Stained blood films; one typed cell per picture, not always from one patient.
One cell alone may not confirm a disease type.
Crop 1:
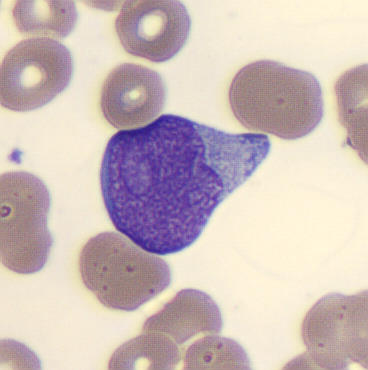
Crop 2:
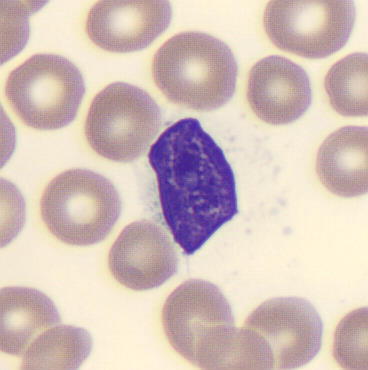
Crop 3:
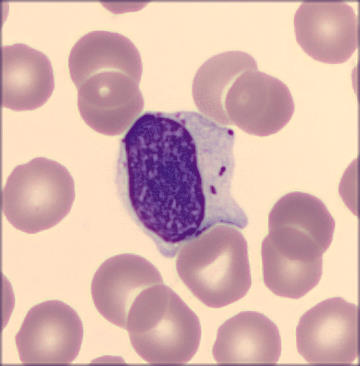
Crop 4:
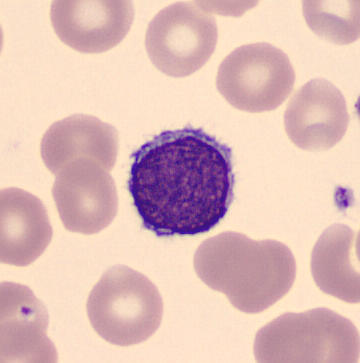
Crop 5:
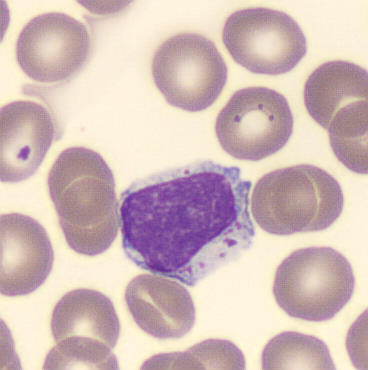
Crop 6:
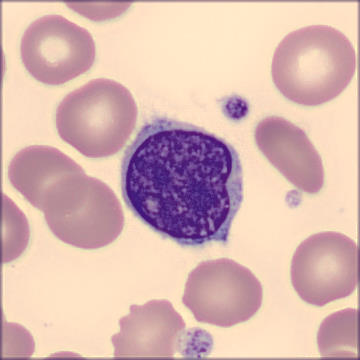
Crop 1: myeloblast
Crop 2: lysed cell
Crop 3: large granular lymphocyte
Crop 4: marginal zone lymphoma cell
Crop 5: large granular lymphocyte
Crop 6: mantle cell lymphoma cell